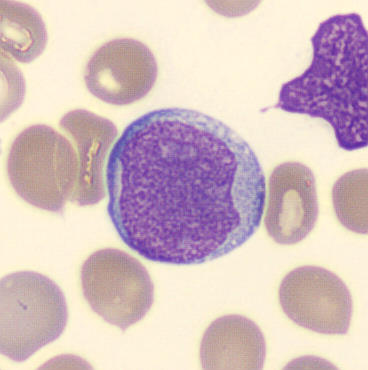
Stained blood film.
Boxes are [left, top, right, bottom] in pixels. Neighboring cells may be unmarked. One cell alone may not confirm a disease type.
[102, 104, 271, 270]: monoblast